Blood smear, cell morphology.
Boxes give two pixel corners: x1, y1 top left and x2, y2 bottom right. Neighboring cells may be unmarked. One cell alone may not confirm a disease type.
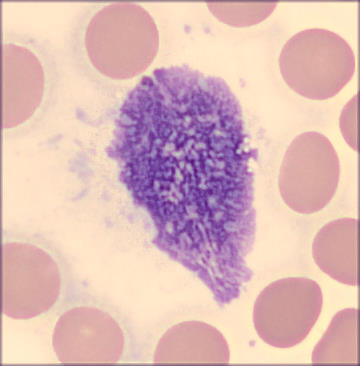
Lysed cell: x1=108 y1=57 x2=259 y2=309